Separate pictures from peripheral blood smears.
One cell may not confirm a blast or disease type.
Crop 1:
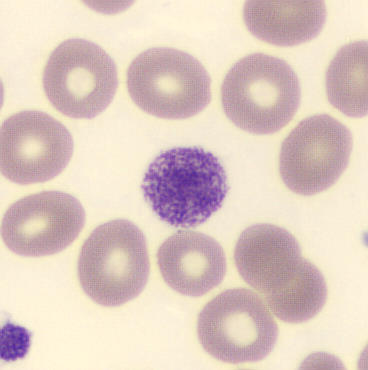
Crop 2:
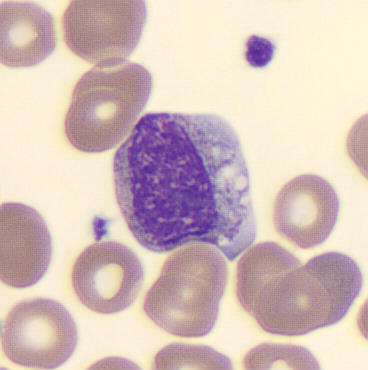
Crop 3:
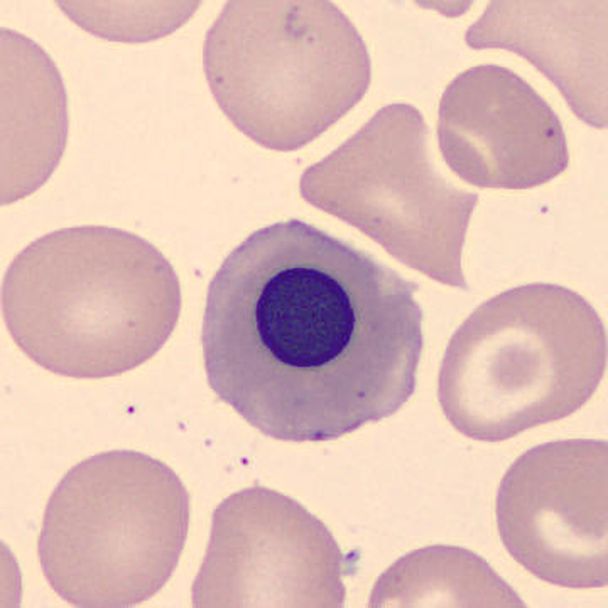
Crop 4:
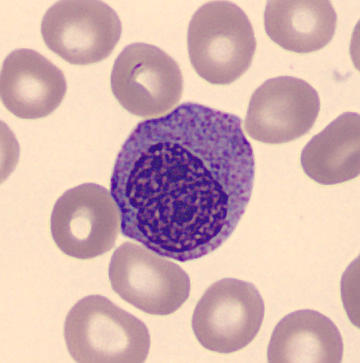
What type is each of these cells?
Crop 1: giant platelet
Crop 2: myelocyte
Crop 3: erythroblast
Crop 4: hyperbasophilic/activated lymphocyte